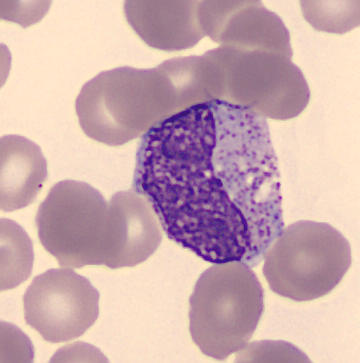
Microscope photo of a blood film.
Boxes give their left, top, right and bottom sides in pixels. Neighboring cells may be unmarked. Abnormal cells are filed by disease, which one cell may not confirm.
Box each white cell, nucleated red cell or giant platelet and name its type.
Metamyelocyte: left=132, top=98, right=282, bottom=267